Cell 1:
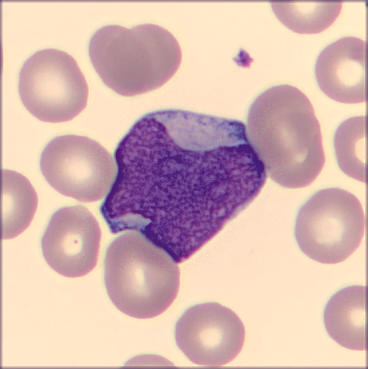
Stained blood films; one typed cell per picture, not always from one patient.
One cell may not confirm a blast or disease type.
Myeloblast.
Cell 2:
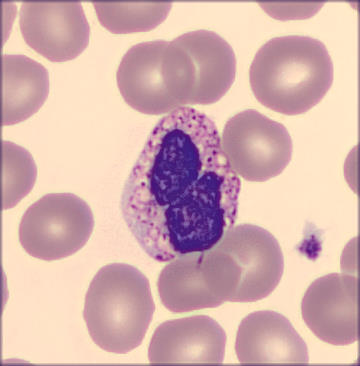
Basophil.